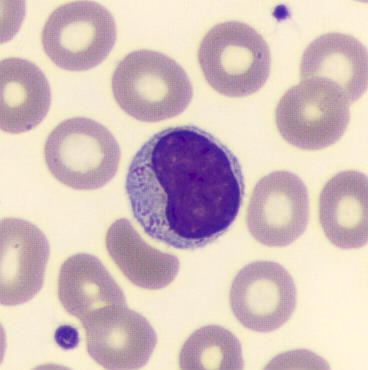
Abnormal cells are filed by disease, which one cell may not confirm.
Stained blood film.
Large granular lymphocyte.